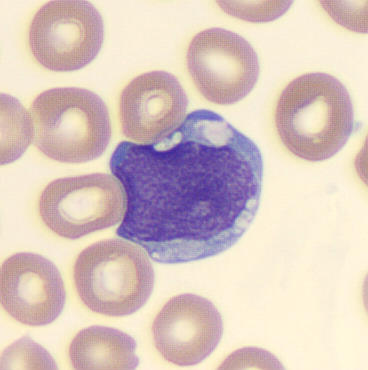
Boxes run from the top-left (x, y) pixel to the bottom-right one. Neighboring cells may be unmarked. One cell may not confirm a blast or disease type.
Peripheral blood smear.
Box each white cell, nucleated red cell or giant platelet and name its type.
Undifferentiated blast: (107, 107) to (271, 267)